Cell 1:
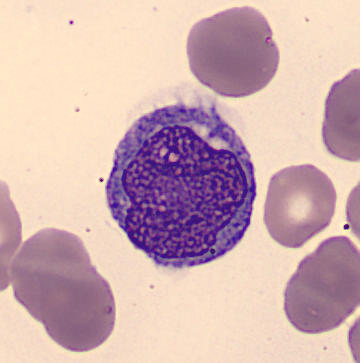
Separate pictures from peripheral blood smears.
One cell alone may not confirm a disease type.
Monoblast.
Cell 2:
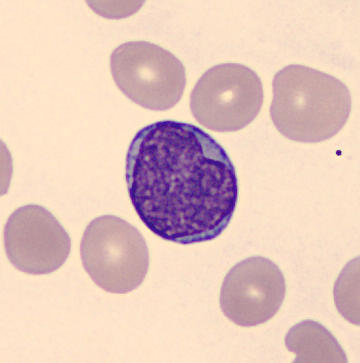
Lymphoblast.
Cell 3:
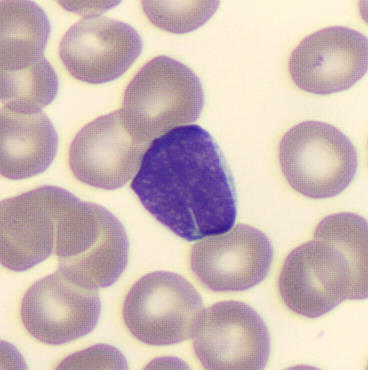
Follicular lymphoma cell.
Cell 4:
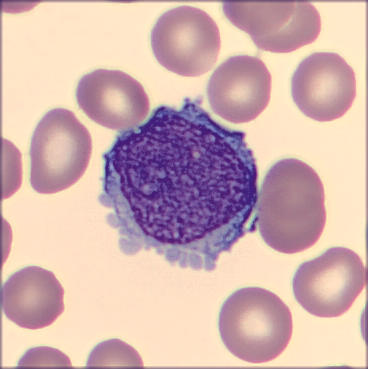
Lymphoblast.